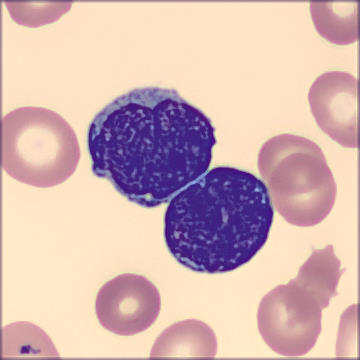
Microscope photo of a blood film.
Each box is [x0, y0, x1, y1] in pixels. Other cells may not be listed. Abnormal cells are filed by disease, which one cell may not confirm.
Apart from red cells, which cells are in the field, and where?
Undifferentiated blast: [85, 82, 218, 210]
Undifferentiated blast: [162, 165, 275, 275]